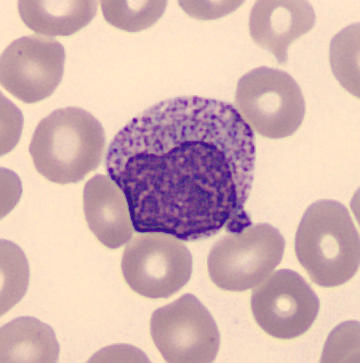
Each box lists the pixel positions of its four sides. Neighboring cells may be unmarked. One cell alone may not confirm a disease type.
Stained blood film.
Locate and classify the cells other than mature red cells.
Myelocyte: left=104, top=93, right=258, bottom=243